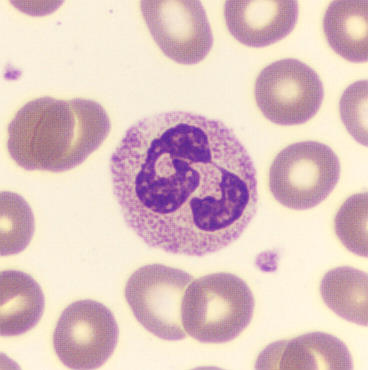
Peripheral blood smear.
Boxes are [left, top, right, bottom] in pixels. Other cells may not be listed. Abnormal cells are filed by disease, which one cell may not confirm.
[107, 104, 260, 258]: neutrophil